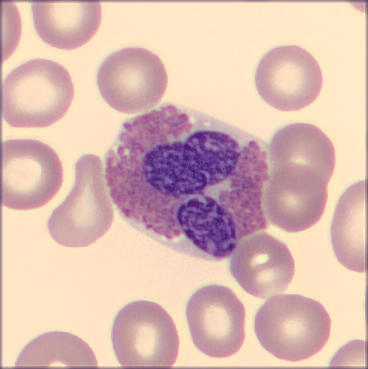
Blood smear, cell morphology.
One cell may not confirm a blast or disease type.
The cell is an eosinophil.